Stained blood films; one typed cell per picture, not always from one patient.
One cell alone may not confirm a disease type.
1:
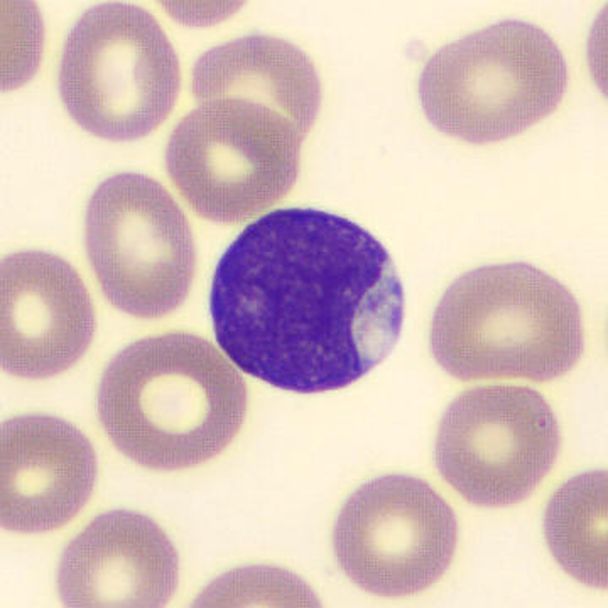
Undifferentiated blast.
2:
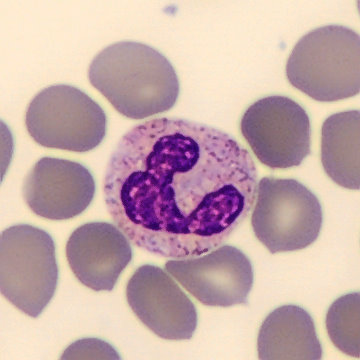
Neutrophil.
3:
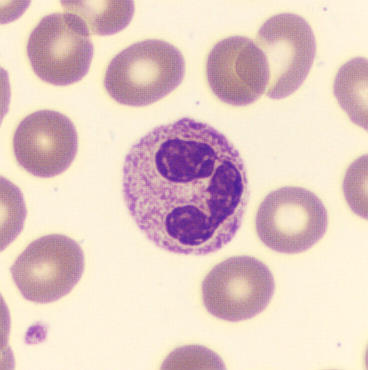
Neutrophil.
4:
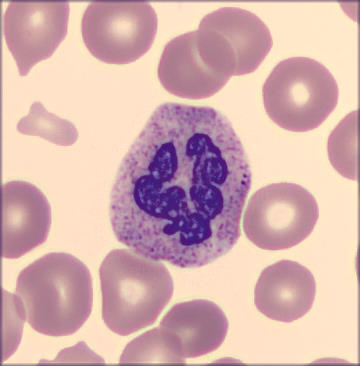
Neutrophil.
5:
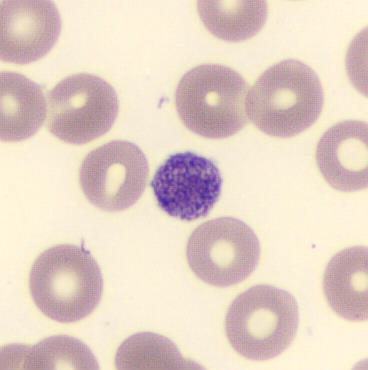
Giant platelet.
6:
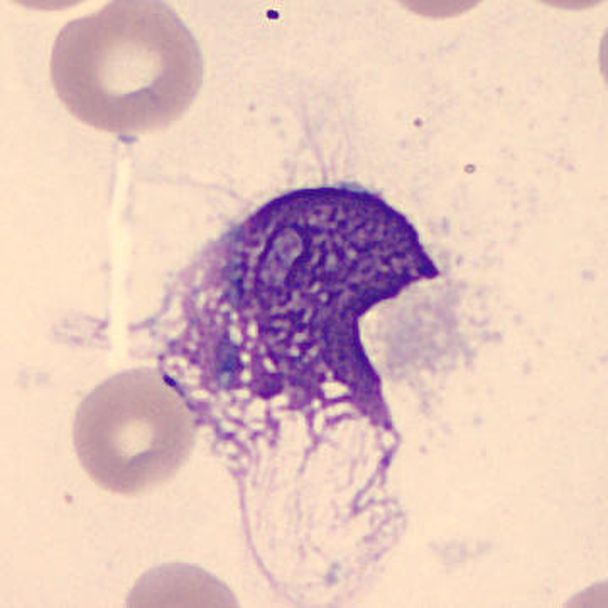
Lysed cell.